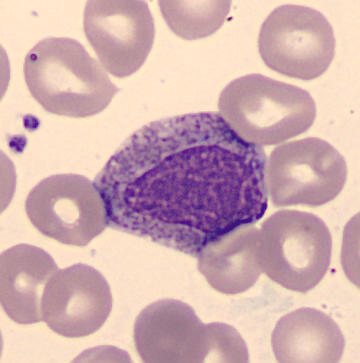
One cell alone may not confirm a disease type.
Blood smear, cell morphology.
Classified as a myelocyte.